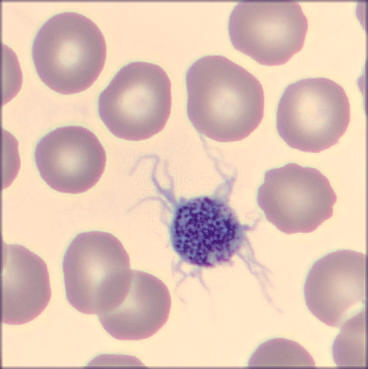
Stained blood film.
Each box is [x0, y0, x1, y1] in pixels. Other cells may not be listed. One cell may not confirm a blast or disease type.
[166, 191, 243, 270]: giant platelet